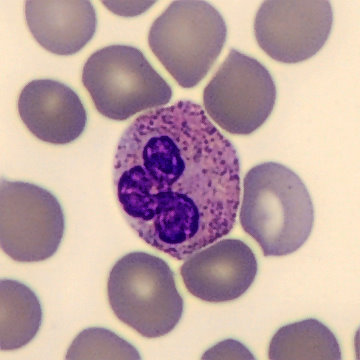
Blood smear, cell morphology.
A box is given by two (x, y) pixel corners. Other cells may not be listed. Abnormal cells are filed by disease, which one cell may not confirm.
Neutrophil: (108, 98)-(243, 261)